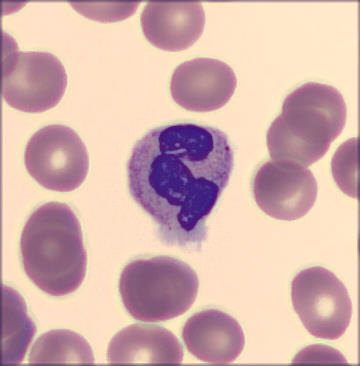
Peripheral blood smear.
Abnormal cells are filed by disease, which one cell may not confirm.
Classified as a neutrophil.